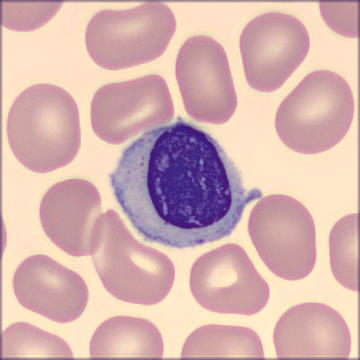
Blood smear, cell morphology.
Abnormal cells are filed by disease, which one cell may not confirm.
This is a large granular lymphocyte.